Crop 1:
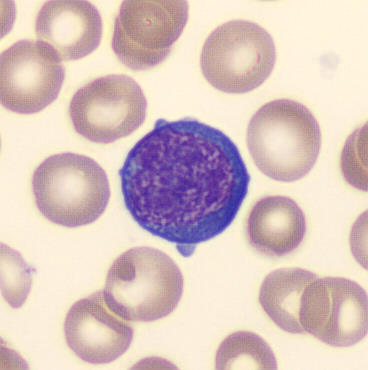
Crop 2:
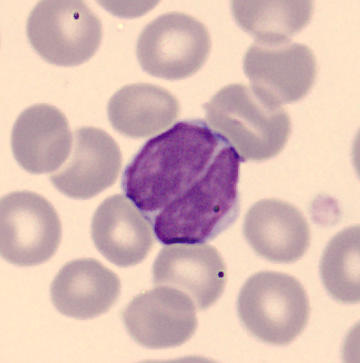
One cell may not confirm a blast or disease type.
Separate pictures from peripheral blood smears.
Crop 1: hyperbasophilic/activated lymphocyte
Crop 2: follicular lymphoma cell